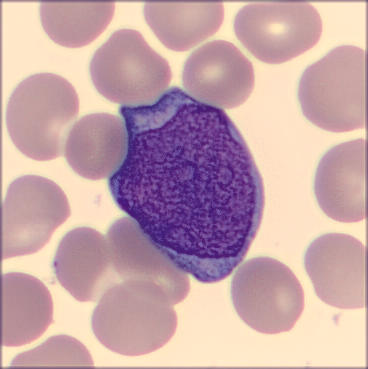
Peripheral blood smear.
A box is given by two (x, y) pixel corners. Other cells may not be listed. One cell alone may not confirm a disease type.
(108, 88)-(263, 284): myeloblast